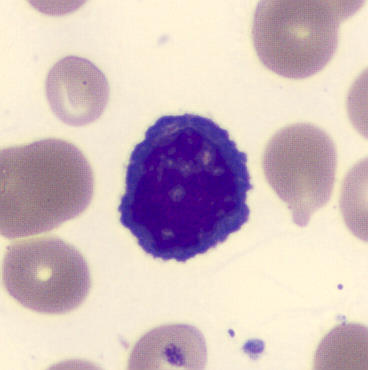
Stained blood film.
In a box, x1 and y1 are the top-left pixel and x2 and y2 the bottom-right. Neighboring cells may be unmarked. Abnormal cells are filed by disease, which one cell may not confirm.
Hyperbasophilic/activated lymphocyte: x1=116 y1=108 x2=255 y2=264